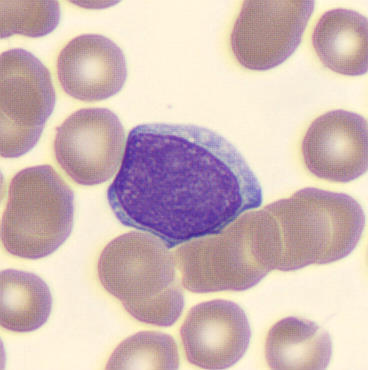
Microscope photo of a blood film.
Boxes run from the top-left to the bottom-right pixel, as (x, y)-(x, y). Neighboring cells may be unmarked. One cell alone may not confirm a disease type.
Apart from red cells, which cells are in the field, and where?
Lymphoblast: (105, 116)-(261, 250)